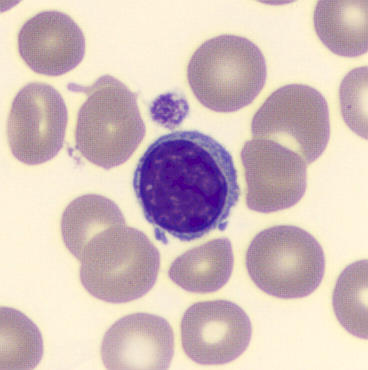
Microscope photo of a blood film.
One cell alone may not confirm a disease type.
Lymphocyte.